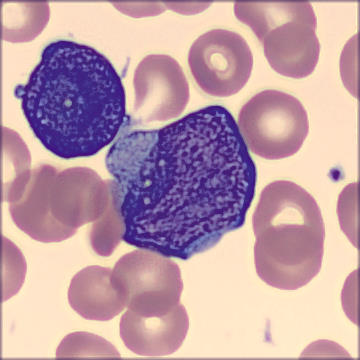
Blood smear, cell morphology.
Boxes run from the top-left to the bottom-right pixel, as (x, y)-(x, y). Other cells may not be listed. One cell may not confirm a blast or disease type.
Lymphoblast: (16, 40)-(128, 159)
Lymphoblast: (105, 105)-(259, 259)